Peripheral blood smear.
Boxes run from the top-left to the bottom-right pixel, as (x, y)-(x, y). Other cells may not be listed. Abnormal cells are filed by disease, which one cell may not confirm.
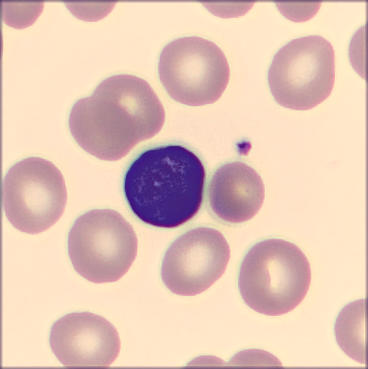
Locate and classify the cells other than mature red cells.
Chronic lymphocytic leukemia cell: (122, 141)-(204, 228)